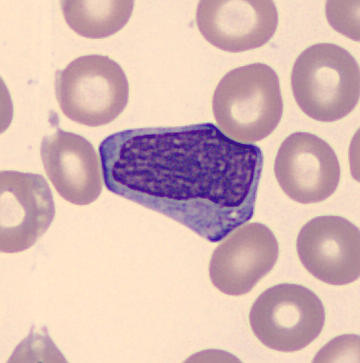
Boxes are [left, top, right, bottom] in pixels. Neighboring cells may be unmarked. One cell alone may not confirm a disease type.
Microscope photo of a blood film.
Hyperbasophilic/activated lymphocyte: [97, 120, 264, 244]